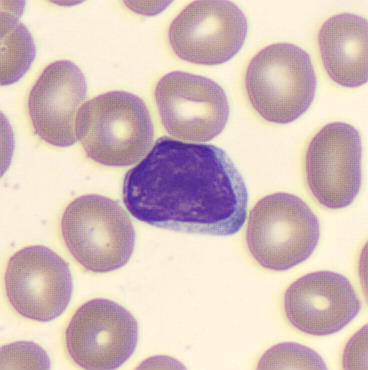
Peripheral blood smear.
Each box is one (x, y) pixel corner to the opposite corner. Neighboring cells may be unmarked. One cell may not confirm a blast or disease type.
Chronic lymphocytic leukemia cell: (121, 135) to (251, 240)